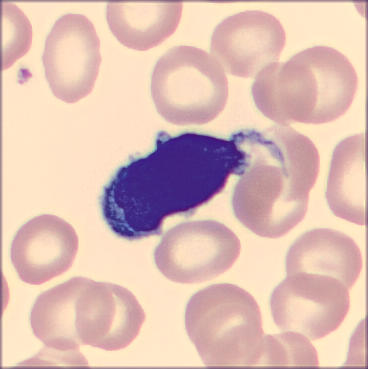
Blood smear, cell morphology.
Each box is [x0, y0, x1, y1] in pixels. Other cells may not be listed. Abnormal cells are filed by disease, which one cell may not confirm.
Sézary cell: [97, 128, 248, 241]